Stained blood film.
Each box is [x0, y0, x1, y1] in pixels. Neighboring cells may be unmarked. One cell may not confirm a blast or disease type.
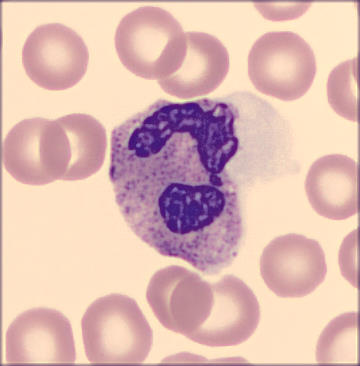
Neutrophil: [107, 97, 244, 273]